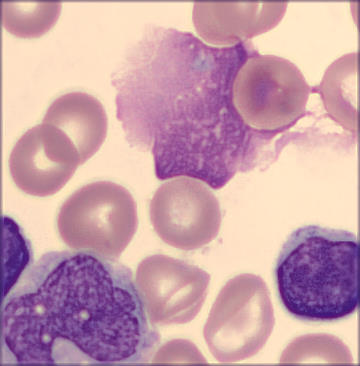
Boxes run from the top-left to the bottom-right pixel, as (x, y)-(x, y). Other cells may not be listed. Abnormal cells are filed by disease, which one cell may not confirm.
Peripheral blood smear.
Monocyte: (6, 256)-(155, 363)
Lysed cell: (106, 5)-(288, 175)
Chronic lymphocytic leukemia cell: (272, 222)-(359, 322)
3 cells are marked: monocyte (1), lysed cell (1) and chronic lymphocytic leukemia cell (1).